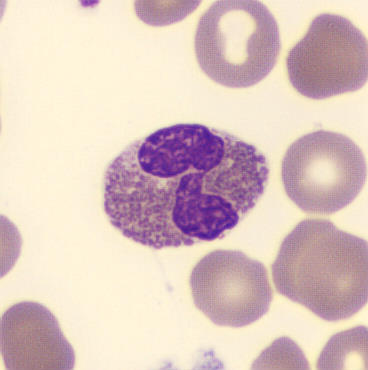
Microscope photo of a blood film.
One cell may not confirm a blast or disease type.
This is an eosinophil.